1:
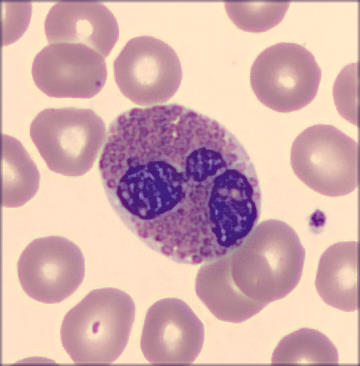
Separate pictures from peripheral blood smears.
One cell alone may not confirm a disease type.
Eosinophil.
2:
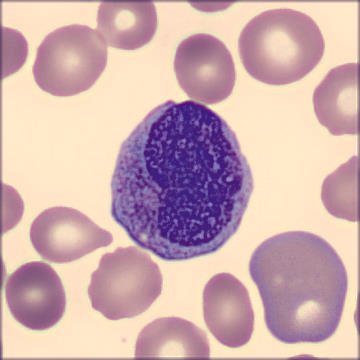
Acute promyelocytic leukemia (AML-M3) cell.
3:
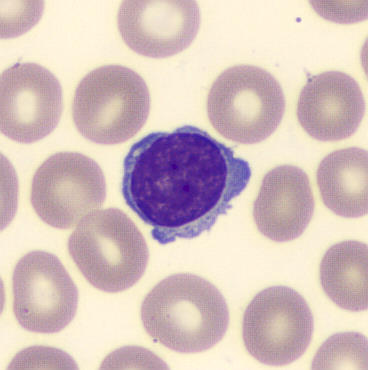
Lymphocyte.
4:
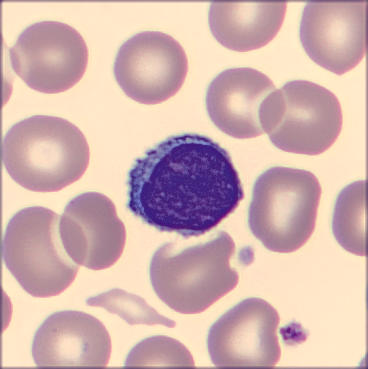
Lymphocyte.